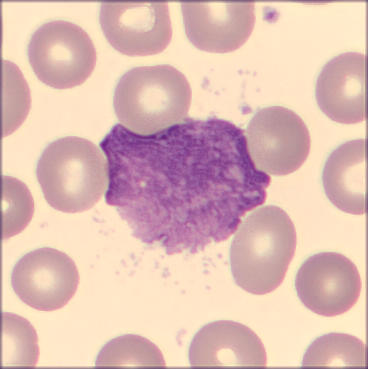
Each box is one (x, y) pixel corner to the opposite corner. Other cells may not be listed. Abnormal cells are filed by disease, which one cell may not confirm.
Peripheral blood smear.
(96, 114) to (266, 256): lysed cell